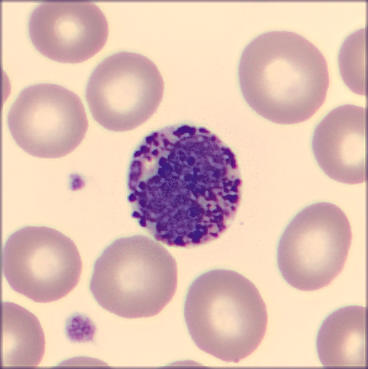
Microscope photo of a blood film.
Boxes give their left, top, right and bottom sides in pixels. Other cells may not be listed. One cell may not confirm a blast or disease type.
Basophil: left=125, top=122, right=243, bottom=248